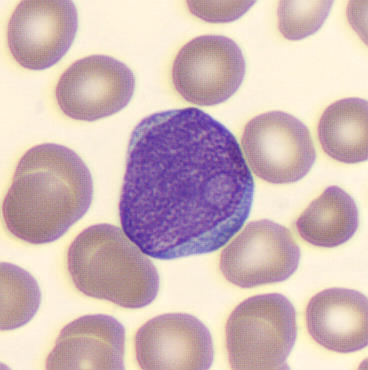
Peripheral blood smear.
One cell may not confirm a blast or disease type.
Lymphoblast.